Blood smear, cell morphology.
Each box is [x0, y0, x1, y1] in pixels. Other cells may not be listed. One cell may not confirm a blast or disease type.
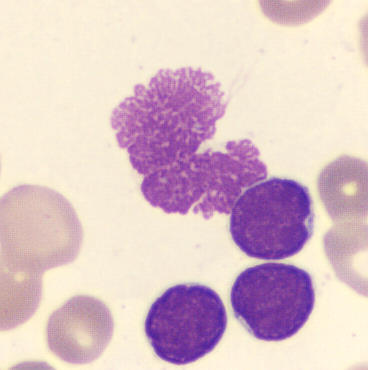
4 cells are marked: follicular lymphoma cell (3) and lysed cell (1).
Lysed cell: [127, 72, 231, 214]
Follicular lymphoma cell: [142, 278, 228, 366]
Follicular lymphoma cell: [228, 175, 315, 261]
Follicular lymphoma cell: [228, 261, 315, 341]